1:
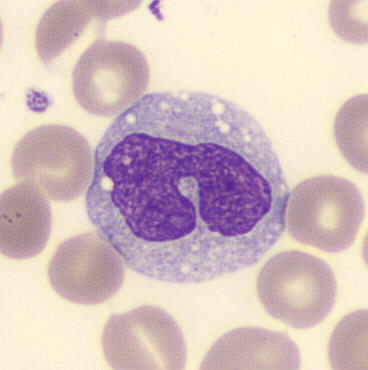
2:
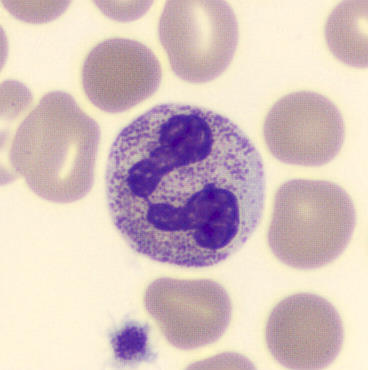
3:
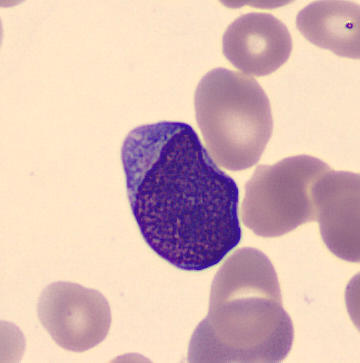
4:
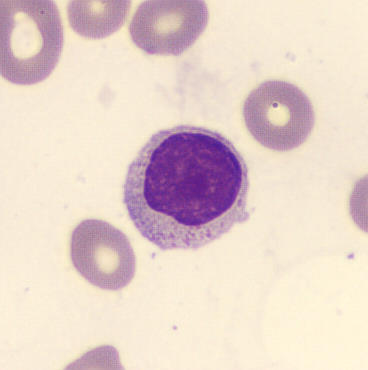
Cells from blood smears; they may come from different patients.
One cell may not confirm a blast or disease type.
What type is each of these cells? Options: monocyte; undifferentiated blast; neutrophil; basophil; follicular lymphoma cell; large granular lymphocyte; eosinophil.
1: monocyte
2: neutrophil
3: undifferentiated blast
4: large granular lymphocyte